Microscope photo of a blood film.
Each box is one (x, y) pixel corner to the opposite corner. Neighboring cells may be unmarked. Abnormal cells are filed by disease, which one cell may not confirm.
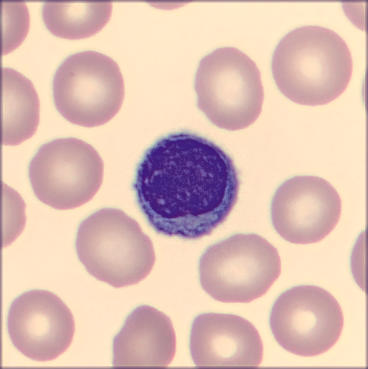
(131, 128) to (240, 240): lymphocyte